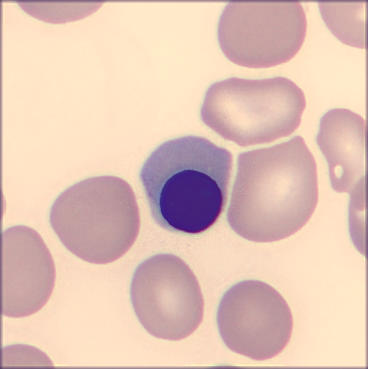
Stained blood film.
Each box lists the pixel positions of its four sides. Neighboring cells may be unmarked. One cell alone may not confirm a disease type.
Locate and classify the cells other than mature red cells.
Erythroblast: left=139, top=134, right=231, bottom=233